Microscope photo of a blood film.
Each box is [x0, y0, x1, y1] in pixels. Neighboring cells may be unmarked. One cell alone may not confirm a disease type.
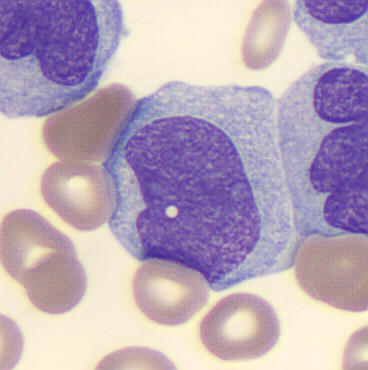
4 cells are marked: monoblast (4).
Monoblast: [0, 0, 131, 121]
Monoblast: [102, 77, 295, 291]
Monoblast: [273, 61, 368, 242]
Monoblast: [288, 0, 368, 67]